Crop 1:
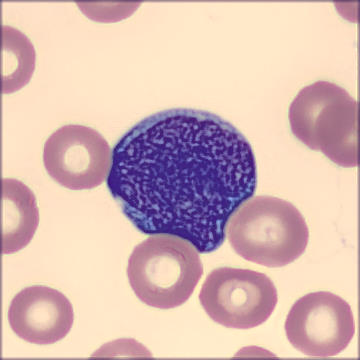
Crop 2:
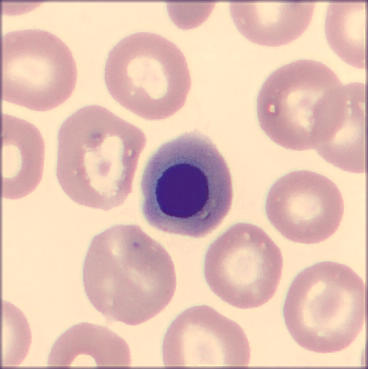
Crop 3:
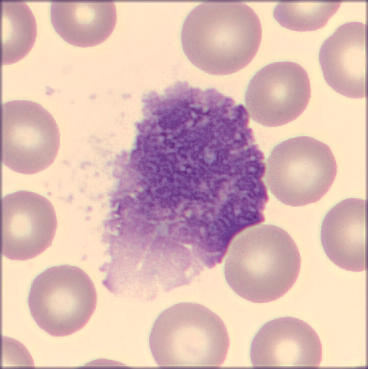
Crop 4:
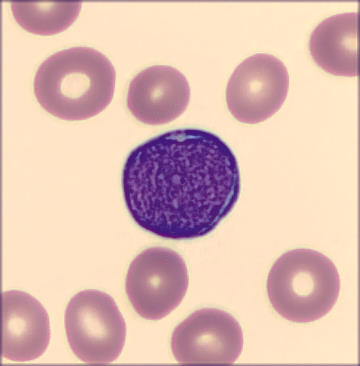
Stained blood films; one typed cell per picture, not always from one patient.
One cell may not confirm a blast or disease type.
Crop 1: undifferentiated blast
Crop 2: erythroblast
Crop 3: lysed cell
Crop 4: lymphoblast